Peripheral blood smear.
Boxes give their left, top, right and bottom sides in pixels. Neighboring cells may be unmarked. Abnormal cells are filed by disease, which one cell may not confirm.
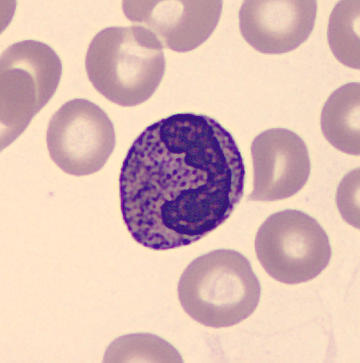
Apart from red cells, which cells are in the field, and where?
Neutrophil: left=117, top=110, right=247, bottom=252